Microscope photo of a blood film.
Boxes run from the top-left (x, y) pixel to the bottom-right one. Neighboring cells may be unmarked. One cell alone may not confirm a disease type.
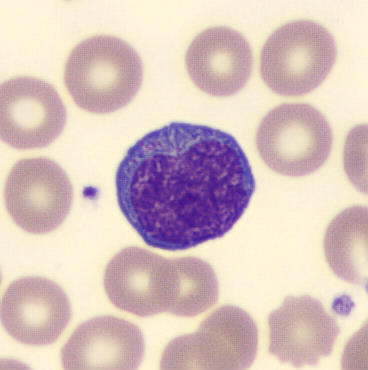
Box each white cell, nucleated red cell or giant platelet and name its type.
Hyperbasophilic/activated lymphocyte: (113, 118) to (258, 253)